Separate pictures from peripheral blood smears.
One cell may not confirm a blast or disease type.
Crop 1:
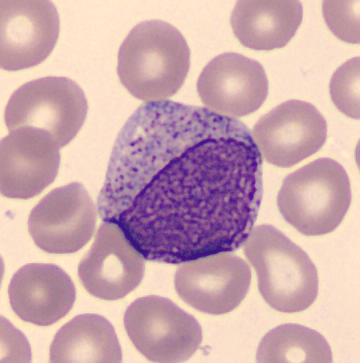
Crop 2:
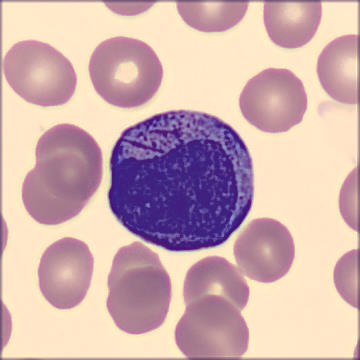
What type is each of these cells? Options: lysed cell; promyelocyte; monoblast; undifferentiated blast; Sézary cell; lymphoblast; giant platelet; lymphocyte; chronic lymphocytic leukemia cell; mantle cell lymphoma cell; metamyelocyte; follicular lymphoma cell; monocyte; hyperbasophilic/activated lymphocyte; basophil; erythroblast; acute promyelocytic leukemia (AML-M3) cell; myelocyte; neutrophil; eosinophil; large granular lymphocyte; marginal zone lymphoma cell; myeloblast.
Crop 1: myelocyte
Crop 2: acute promyelocytic leukemia (AML-M3) cell